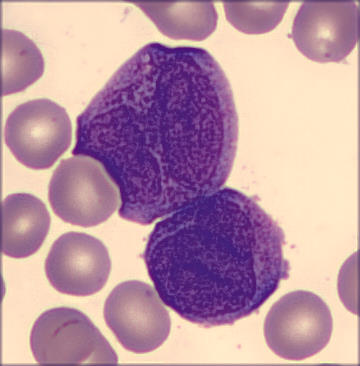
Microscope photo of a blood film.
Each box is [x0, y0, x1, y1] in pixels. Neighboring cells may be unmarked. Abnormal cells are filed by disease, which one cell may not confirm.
Acute promyelocytic leukemia (AML-M3) cell: [73, 43, 239, 224]
Acute promyelocytic leukemia (AML-M3) cell: [139, 188, 288, 329]